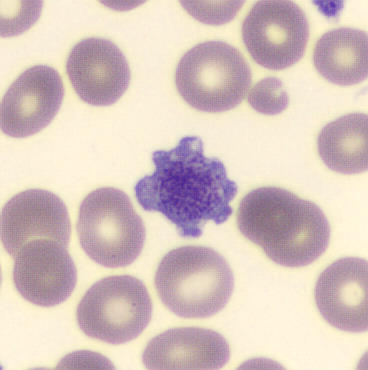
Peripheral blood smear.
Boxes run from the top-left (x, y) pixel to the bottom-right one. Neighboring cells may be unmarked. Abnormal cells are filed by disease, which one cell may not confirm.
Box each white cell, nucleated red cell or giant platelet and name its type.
Giant platelet: (134, 133) to (238, 239)